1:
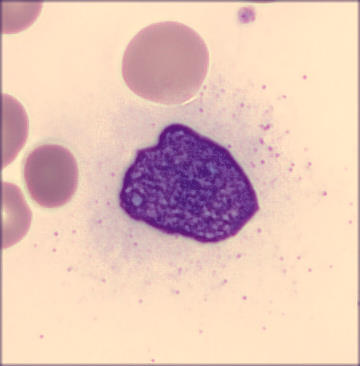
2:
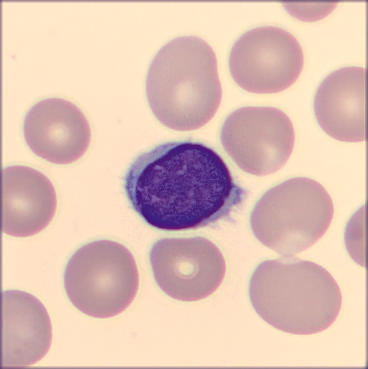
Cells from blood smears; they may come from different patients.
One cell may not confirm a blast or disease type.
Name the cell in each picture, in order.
1: lysed cell
2: lymphocyte